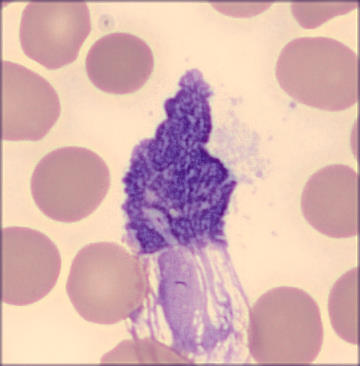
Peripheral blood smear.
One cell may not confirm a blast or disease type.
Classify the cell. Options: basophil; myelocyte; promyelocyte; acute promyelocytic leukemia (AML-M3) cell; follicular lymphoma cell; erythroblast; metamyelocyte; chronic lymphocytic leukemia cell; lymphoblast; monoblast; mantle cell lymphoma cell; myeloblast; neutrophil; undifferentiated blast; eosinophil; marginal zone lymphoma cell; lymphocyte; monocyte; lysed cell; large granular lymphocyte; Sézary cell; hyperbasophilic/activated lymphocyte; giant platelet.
This is a lysed cell.